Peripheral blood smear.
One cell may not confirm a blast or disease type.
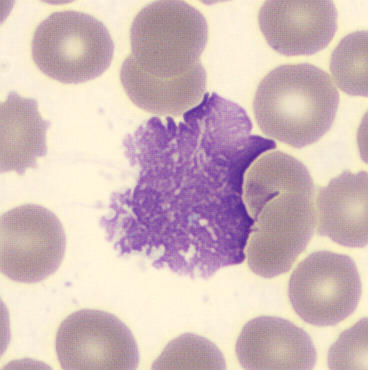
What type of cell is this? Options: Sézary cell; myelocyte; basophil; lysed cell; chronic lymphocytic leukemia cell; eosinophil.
The cell is a lysed cell.